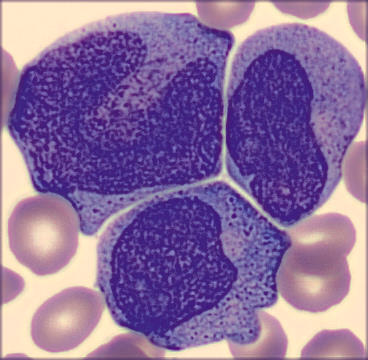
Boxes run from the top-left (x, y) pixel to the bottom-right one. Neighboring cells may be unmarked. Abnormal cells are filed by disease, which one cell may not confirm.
Microscope photo of a blood film.
(10, 10) to (231, 234): acute promyelocytic leukemia (AML-M3) cell
(94, 181) to (289, 352): acute promyelocytic leukemia (AML-M3) cell
(222, 22) to (365, 223): acute promyelocytic leukemia (AML-M3) cell
3 cells are marked: acute promyelocytic leukemia (AML-M3) cell (3).